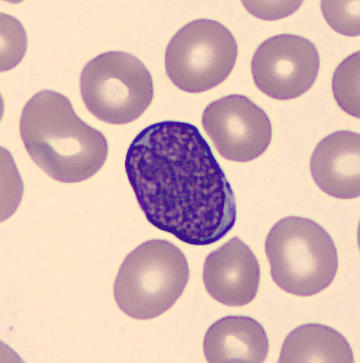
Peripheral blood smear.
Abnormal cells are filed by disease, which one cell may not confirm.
The cell is a lymphoblast.